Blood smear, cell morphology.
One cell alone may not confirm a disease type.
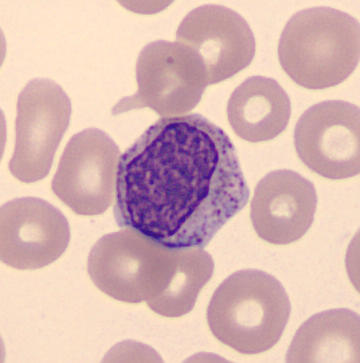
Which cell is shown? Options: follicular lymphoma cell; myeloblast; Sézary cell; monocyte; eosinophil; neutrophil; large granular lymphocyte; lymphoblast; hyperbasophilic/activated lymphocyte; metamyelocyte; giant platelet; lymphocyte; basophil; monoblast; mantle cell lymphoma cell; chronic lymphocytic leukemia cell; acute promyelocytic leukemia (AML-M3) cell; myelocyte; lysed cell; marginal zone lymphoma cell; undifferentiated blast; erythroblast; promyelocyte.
Myelocyte.